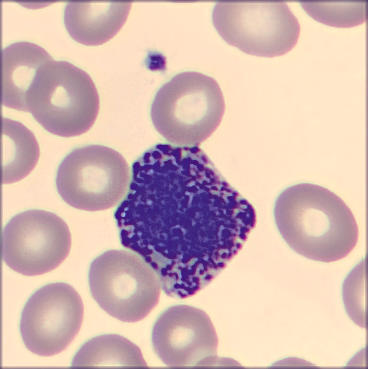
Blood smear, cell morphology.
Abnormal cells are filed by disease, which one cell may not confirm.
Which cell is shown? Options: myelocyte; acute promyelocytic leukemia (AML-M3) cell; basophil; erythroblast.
This is a basophil.